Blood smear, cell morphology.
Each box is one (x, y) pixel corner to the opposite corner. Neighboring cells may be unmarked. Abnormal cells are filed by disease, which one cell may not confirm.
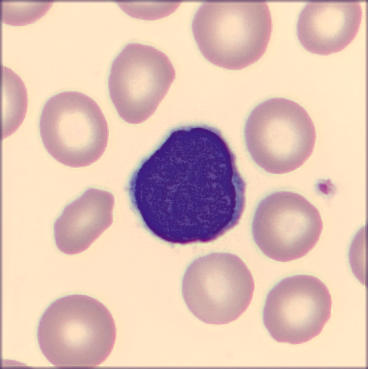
Sézary cell: (126, 121) to (246, 246)